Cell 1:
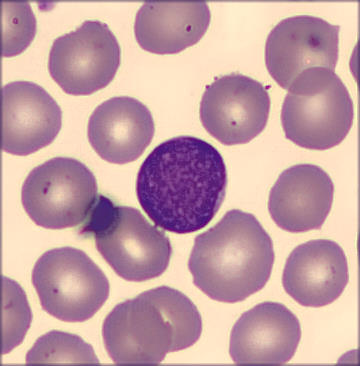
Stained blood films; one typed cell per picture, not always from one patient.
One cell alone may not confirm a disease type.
Follicular lymphoma cell.
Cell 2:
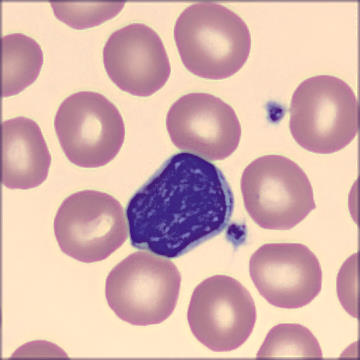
Chronic lymphocytic leukemia cell.